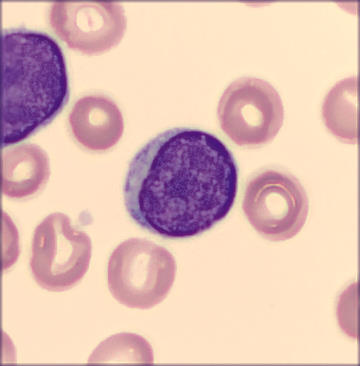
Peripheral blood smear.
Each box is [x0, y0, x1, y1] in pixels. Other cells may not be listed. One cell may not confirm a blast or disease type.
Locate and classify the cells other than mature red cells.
Chronic lymphocytic leukemia cell: [0, 26, 97, 133]
Chronic lymphocytic leukemia cell: [123, 125, 239, 238]